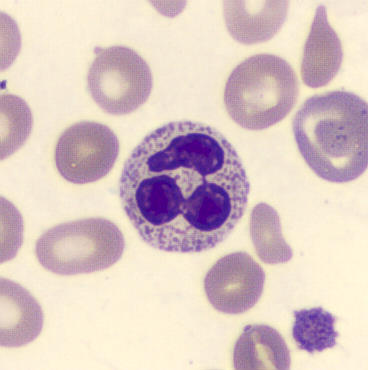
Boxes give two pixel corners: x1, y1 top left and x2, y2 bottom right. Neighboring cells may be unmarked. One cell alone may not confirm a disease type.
Peripheral blood smear.
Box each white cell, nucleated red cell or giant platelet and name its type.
Neutrophil: x1=118 y1=118 x2=253 y2=257